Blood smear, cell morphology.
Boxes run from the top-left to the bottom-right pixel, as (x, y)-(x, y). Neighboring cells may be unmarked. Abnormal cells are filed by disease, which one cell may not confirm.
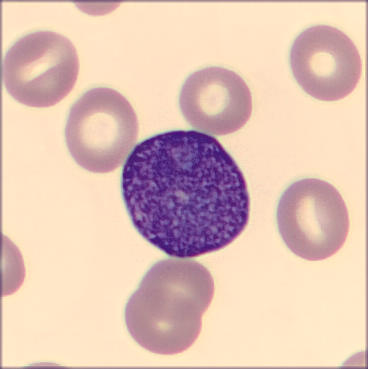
Lymphoblast: (119, 126)-(251, 259)